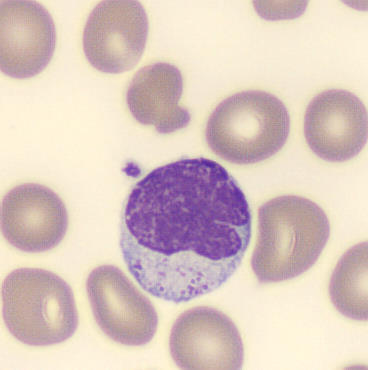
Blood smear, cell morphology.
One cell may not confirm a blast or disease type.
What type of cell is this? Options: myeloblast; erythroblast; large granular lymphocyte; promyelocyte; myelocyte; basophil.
Large granular lymphocyte.